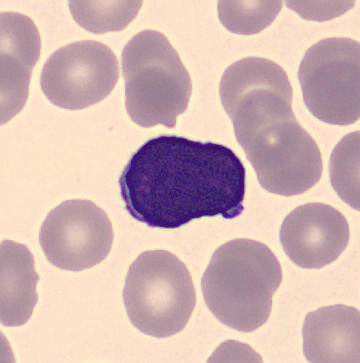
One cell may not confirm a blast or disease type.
Peripheral blood smear.
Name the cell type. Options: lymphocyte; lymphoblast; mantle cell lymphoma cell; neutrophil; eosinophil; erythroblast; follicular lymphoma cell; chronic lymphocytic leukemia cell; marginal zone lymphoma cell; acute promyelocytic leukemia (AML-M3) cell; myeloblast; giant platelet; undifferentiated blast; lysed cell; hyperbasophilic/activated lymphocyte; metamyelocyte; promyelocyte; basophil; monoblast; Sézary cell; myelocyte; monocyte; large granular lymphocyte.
Sézary cell.